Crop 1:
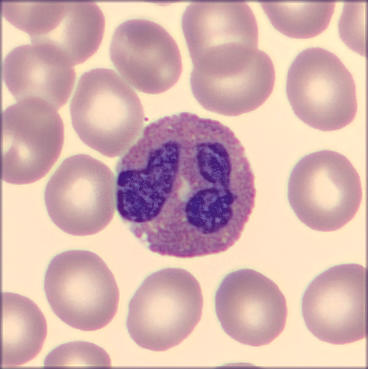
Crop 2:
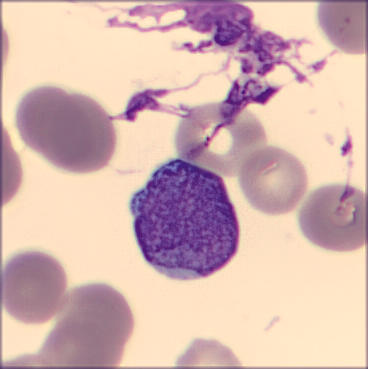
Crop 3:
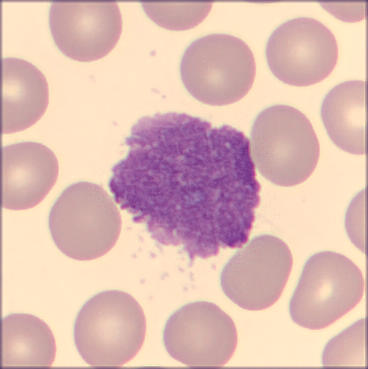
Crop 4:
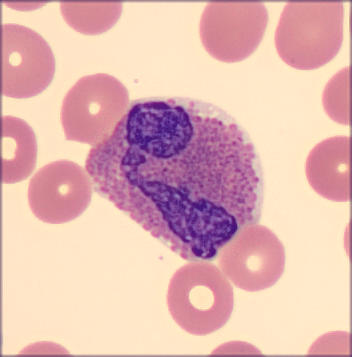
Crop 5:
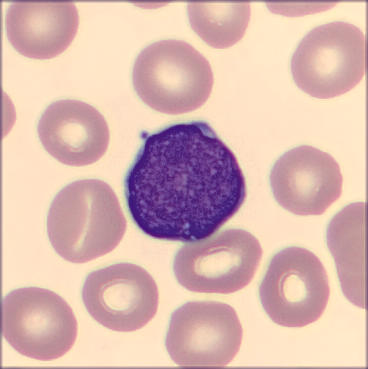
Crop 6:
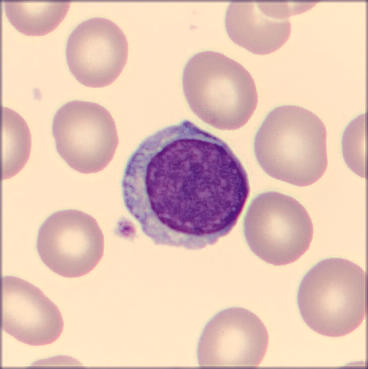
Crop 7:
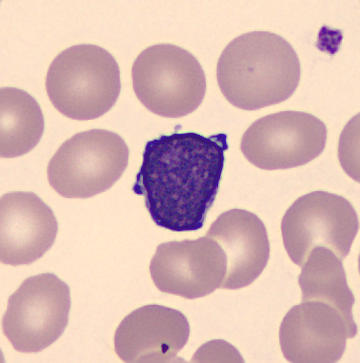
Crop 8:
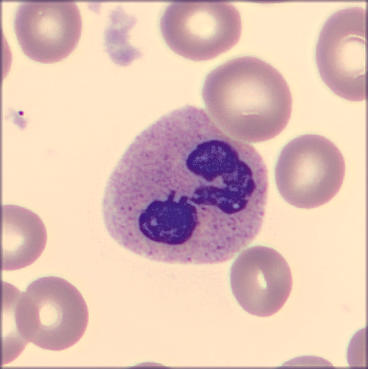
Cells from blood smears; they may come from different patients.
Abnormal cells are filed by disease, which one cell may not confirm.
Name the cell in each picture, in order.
Crop 1: eosinophil
Crop 2: myeloblast
Crop 3: lysed cell
Crop 4: eosinophil
Crop 5: lymphoblast
Crop 6: lymphocyte
Crop 7: Sézary cell
Crop 8: neutrophil